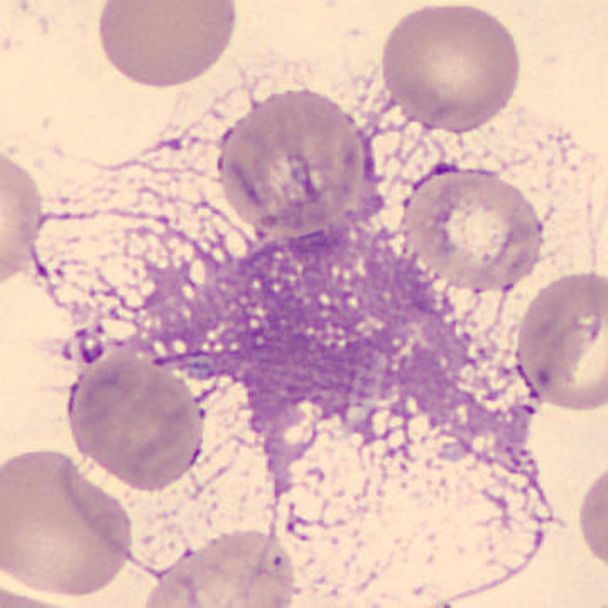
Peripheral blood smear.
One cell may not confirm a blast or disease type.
This is a lysed cell.